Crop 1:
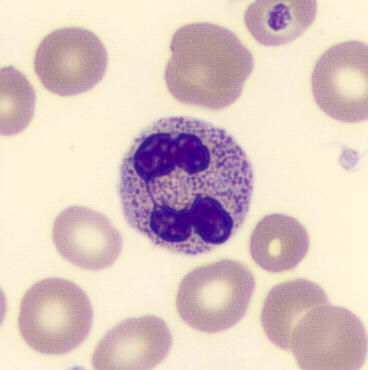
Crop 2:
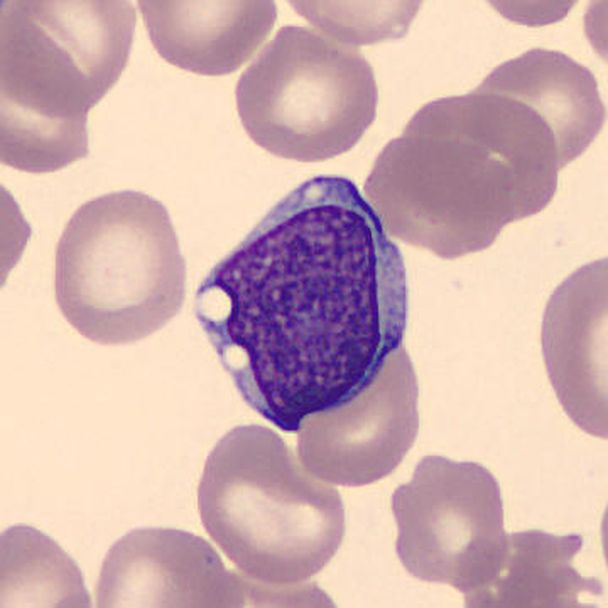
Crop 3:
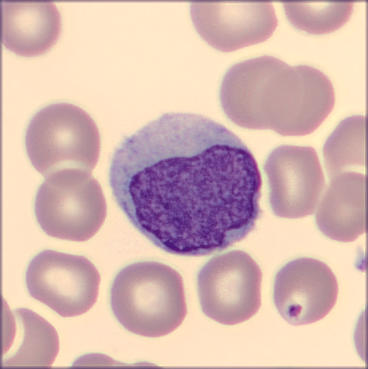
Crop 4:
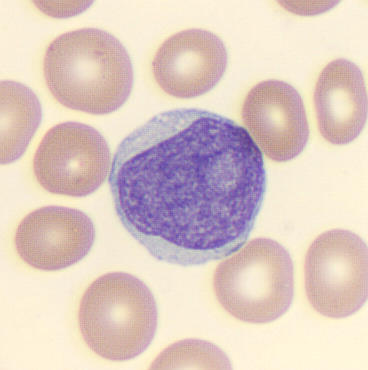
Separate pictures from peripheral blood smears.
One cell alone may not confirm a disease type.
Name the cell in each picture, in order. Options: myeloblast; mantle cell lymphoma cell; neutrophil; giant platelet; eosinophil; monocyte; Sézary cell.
Crop 1: neutrophil
Crop 2: myeloblast
Crop 3: monocyte
Crop 4: mantle cell lymphoma cell